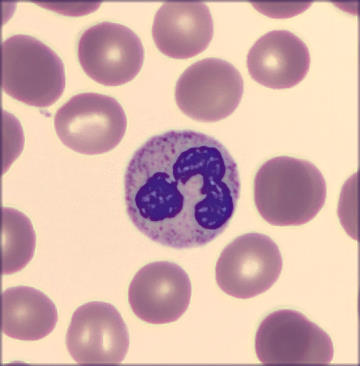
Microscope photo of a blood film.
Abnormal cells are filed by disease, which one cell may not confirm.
The cell is a neutrophil.